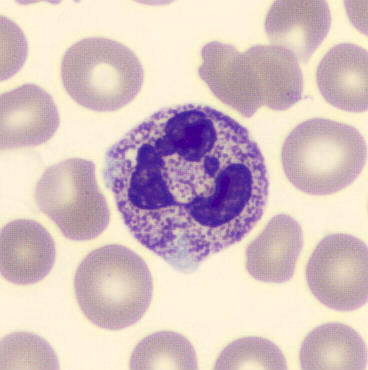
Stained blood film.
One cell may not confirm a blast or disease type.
The cell is a neutrophil.